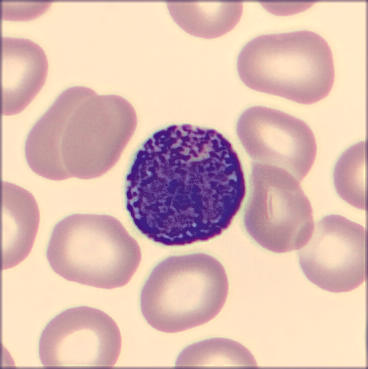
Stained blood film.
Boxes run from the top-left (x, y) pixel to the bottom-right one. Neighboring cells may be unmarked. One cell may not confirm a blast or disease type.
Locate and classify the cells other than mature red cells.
Basophil: (122, 121) to (247, 246)